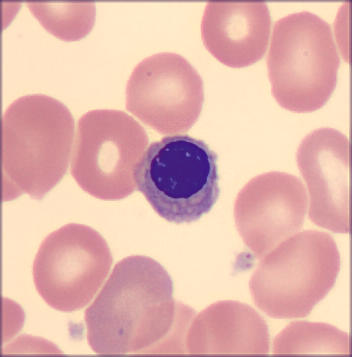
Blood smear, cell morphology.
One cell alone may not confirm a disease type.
Cell type: erythroblast.